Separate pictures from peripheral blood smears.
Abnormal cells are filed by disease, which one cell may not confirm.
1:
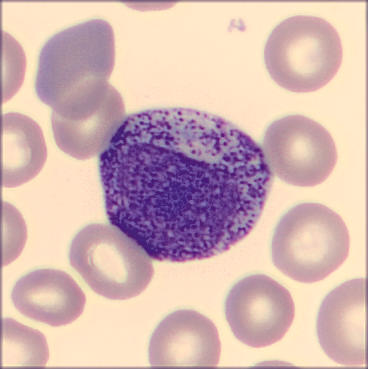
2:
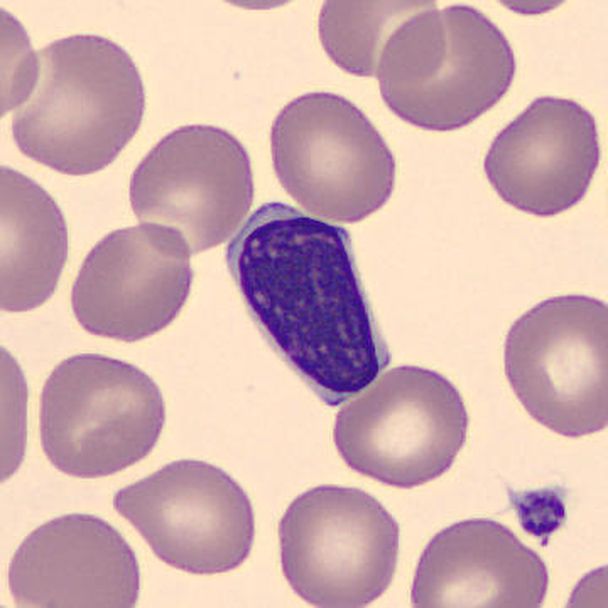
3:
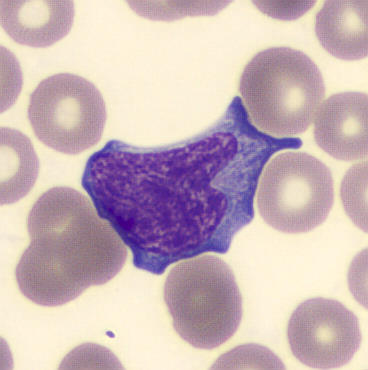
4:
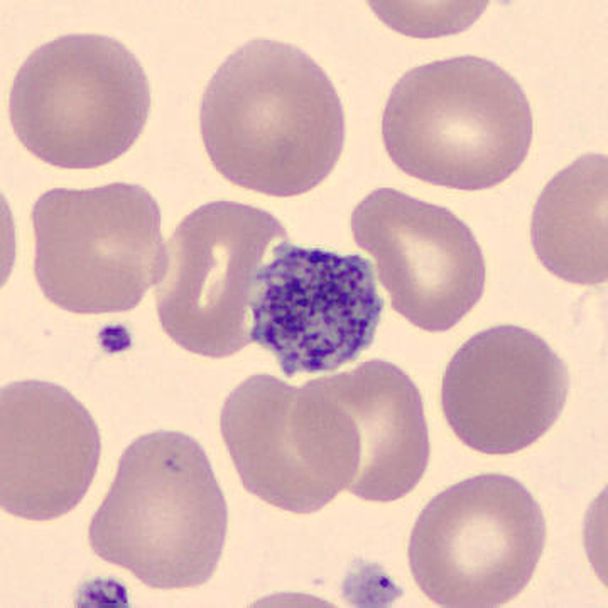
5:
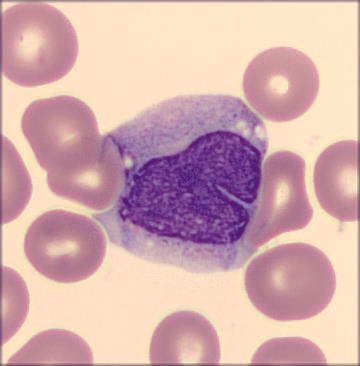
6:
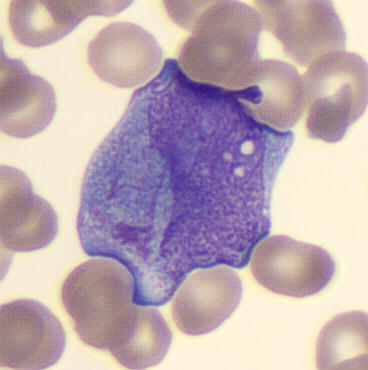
1: promyelocyte
2: chronic lymphocytic leukemia cell
3: hyperbasophilic/activated lymphocyte
4: giant platelet
5: monocyte
6: acute promyelocytic leukemia (AML-M3) cell